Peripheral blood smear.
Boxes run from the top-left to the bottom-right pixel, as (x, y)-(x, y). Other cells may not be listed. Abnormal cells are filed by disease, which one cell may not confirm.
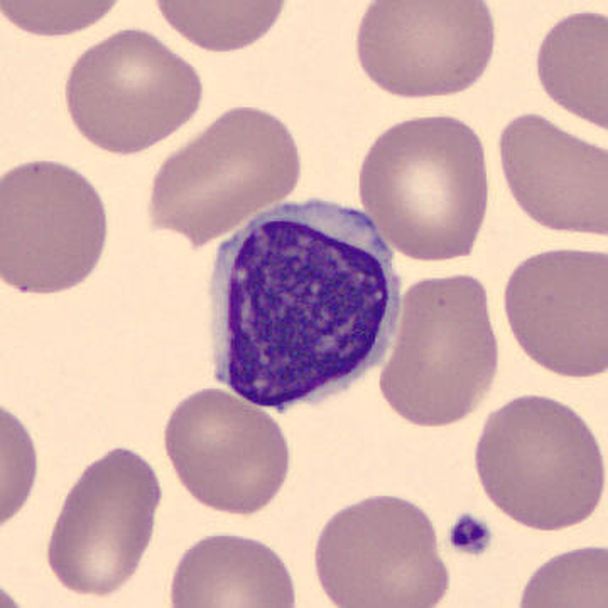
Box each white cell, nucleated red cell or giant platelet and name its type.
Chronic lymphocytic leukemia cell: (211, 196)-(400, 409)